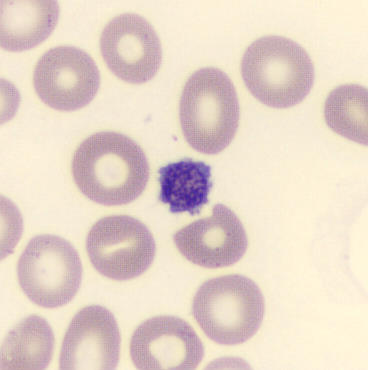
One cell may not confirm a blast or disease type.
Microscope photo of a blood film.
Cell type: giant platelet.